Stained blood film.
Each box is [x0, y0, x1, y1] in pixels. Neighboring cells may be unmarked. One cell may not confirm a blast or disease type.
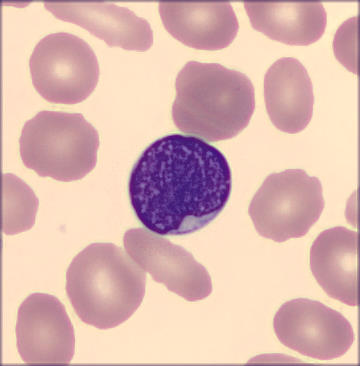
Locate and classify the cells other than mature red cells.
Lymphoblast: [125, 133, 233, 237]